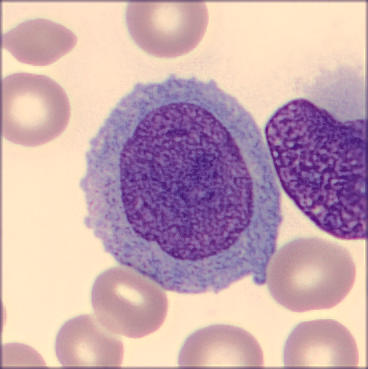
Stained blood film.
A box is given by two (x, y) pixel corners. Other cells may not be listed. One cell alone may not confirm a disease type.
Monoblast: (80, 70)-(280, 296)
Lysed cell: (270, 54)-(355, 240)